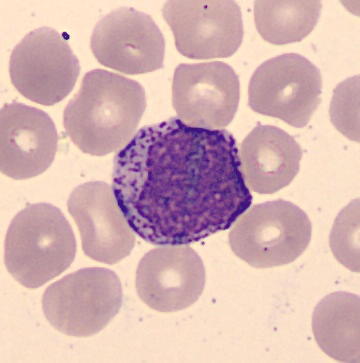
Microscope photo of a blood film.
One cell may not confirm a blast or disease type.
Myelocyte.